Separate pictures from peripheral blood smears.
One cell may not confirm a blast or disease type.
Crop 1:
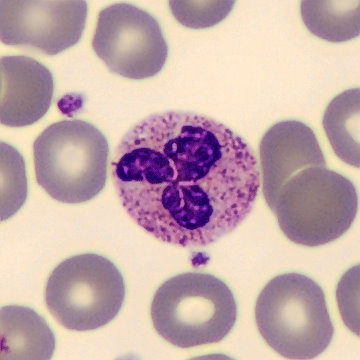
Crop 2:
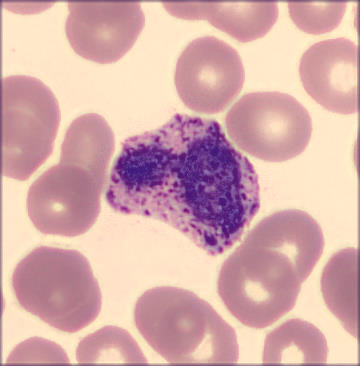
Crop 1: neutrophil
Crop 2: basophil